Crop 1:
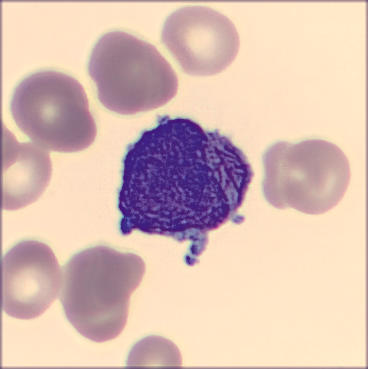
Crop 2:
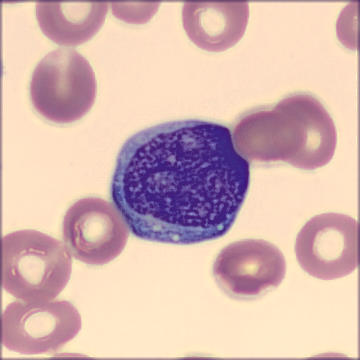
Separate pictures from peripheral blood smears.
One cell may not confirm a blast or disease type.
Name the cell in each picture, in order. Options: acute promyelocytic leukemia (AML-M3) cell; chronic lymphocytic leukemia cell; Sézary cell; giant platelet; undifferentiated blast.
Crop 1: acute promyelocytic leukemia (AML-M3) cell
Crop 2: undifferentiated blast